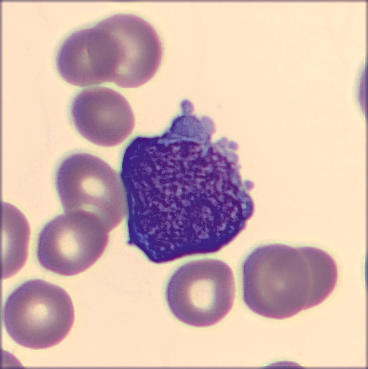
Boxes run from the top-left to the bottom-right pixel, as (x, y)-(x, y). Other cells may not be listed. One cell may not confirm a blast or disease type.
Peripheral blood smear.
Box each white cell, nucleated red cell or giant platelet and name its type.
Lymphoblast: (116, 108)-(256, 266)